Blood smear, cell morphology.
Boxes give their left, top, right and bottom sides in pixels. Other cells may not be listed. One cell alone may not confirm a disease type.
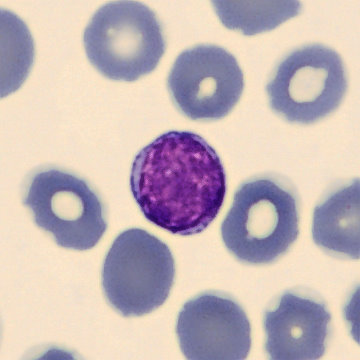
Chronic lymphocytic leukemia cell: left=4, top=341, right=101, bottom=359
Chronic lymphocytic leukemia cell: left=128, top=129, right=228, bottom=235